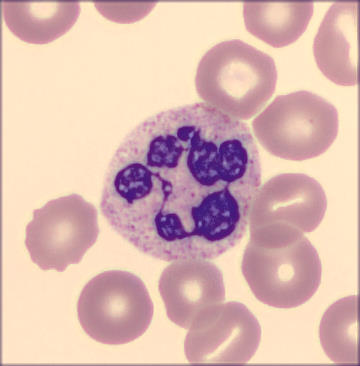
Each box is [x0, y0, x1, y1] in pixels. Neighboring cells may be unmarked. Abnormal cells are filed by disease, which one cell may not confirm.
Microscope photo of a blood film.
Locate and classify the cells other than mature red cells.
Neutrophil: [100, 101, 262, 261]